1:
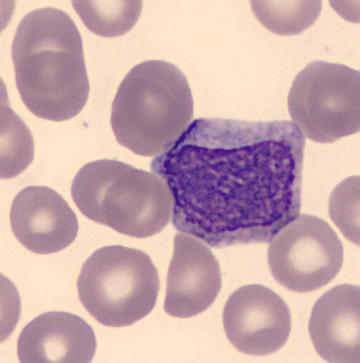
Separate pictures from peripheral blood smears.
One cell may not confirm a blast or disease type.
Myelocyte.
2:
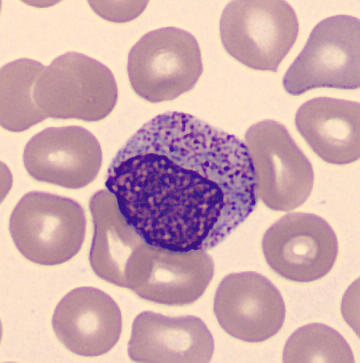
Myelocyte.
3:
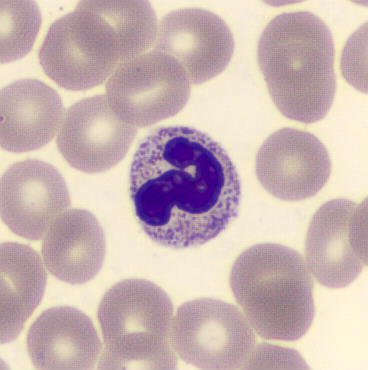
Neutrophil.
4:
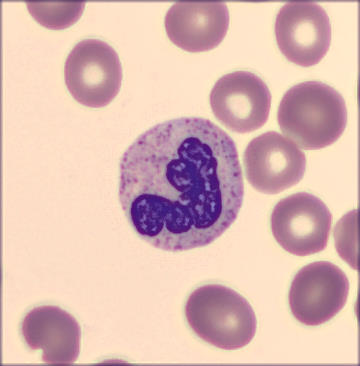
Neutrophil.